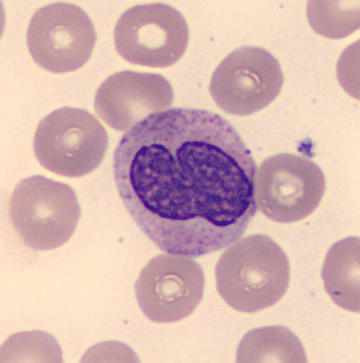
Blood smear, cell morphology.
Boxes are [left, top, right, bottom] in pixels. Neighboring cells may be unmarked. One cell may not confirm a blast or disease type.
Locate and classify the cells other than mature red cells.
Metamyelocyte: [111, 106, 259, 258]